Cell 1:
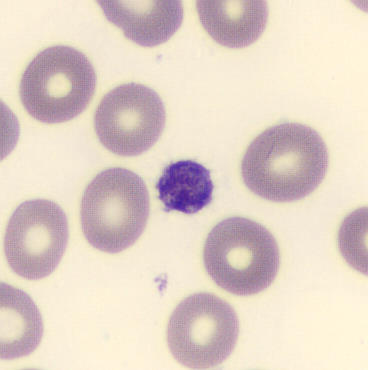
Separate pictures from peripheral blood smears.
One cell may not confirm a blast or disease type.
Giant platelet.
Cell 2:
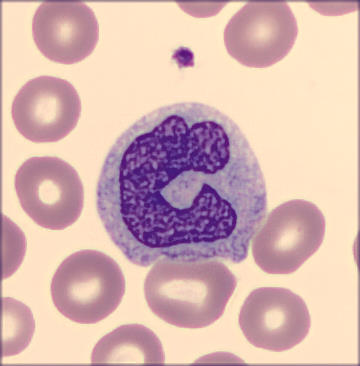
Monocyte.